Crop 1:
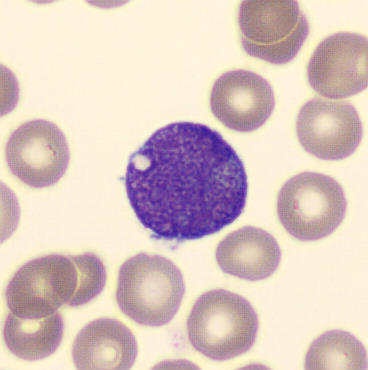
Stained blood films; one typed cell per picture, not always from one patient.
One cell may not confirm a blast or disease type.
Acute promyelocytic leukemia (AML-M3) cell.
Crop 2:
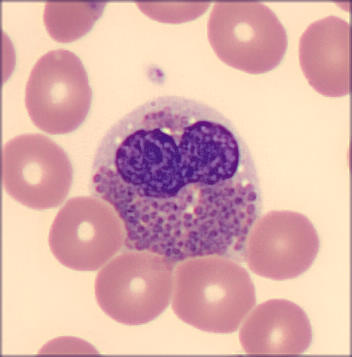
Eosinophil.